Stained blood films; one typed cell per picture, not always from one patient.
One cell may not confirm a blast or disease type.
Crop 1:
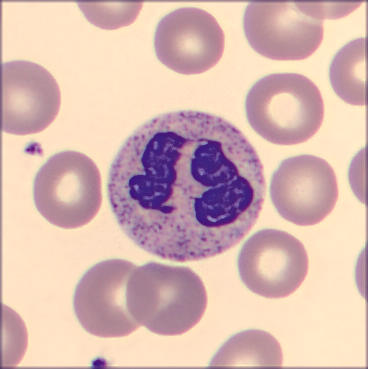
Neutrophil.
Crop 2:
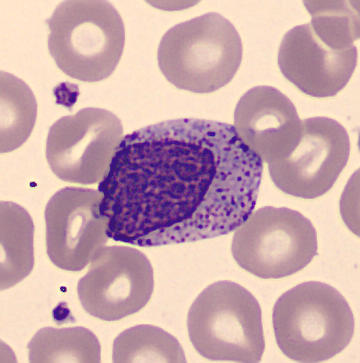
Myelocyte.
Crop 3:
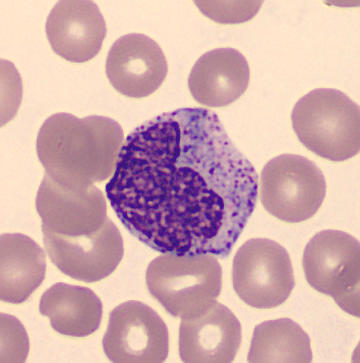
Metamyelocyte.
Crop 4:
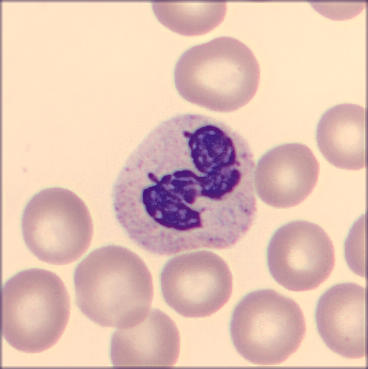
Neutrophil.